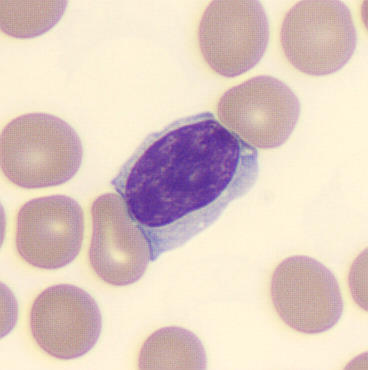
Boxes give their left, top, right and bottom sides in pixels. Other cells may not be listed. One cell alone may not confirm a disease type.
Blood smear, cell morphology.
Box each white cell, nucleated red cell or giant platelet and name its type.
Chronic lymphocytic leukemia cell: left=111, top=107, right=261, bottom=260